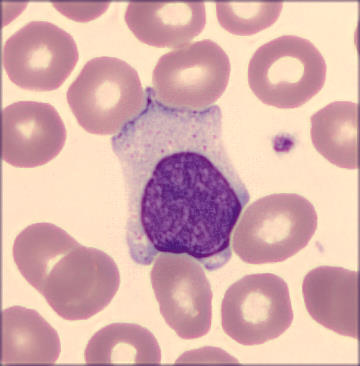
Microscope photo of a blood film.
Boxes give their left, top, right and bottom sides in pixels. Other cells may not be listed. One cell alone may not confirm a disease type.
Large granular lymphocyte: left=114, top=94, right=249, bottom=275